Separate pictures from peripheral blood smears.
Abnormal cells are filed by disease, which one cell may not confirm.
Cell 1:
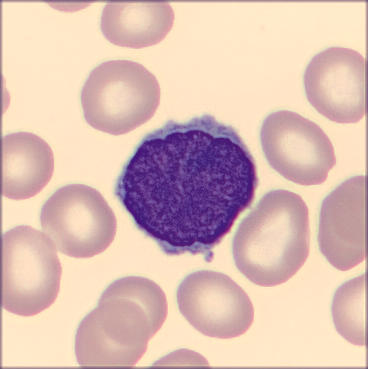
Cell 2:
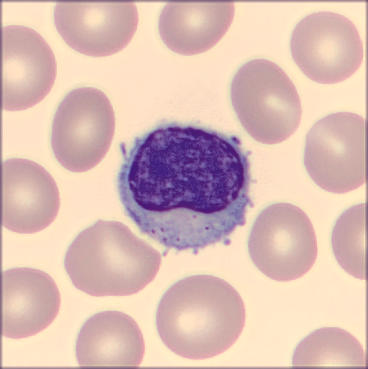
Cell 1: Sézary cell
Cell 2: large granular lymphocyte